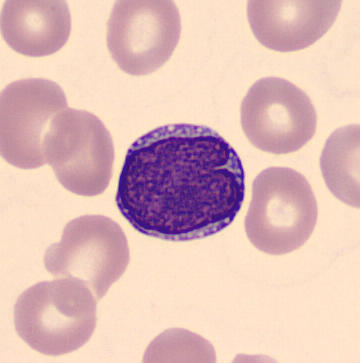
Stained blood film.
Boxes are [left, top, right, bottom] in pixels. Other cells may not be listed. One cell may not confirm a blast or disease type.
Marginal zone lymphoma cell: [115, 120, 247, 243]